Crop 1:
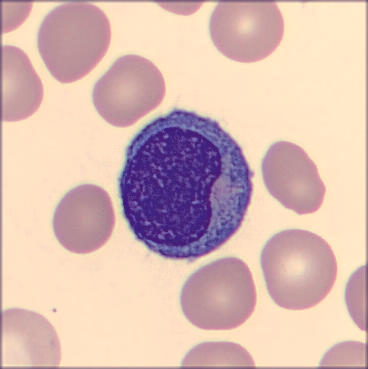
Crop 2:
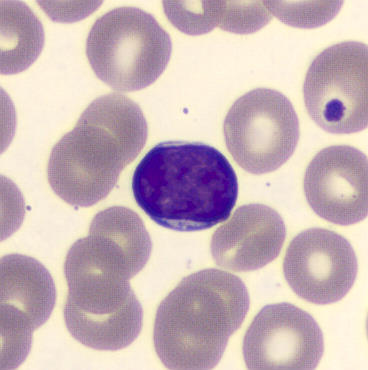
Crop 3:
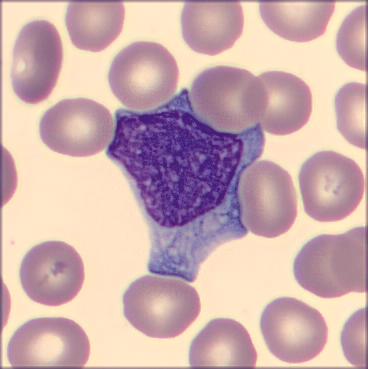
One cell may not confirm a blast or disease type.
Stained blood films; one typed cell per picture, not always from one patient.
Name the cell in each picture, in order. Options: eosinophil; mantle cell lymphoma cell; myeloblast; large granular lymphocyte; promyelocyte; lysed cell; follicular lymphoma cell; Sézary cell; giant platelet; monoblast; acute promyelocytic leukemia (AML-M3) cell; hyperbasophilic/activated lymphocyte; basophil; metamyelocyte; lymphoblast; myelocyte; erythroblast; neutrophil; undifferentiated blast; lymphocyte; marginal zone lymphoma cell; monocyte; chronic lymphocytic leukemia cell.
Crop 1: hyperbasophilic/activated lymphocyte
Crop 2: chronic lymphocytic leukemia cell
Crop 3: hyperbasophilic/activated lymphocyte